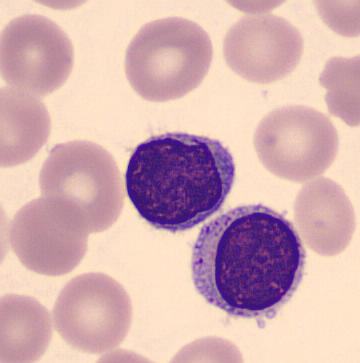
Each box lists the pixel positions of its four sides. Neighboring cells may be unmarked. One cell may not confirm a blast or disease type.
Stained blood film.
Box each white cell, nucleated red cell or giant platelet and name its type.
Chronic lymphocytic leukemia cell: left=124, top=131, right=236, bottom=232
Chronic lymphocytic leukemia cell: left=192, top=208, right=296, bottom=326